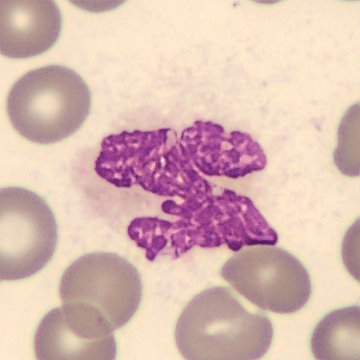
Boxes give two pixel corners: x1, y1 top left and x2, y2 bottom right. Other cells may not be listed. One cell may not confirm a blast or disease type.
Microscope photo of a blood film.
Lysed cell: x1=74 y1=101 x2=276 y2=270